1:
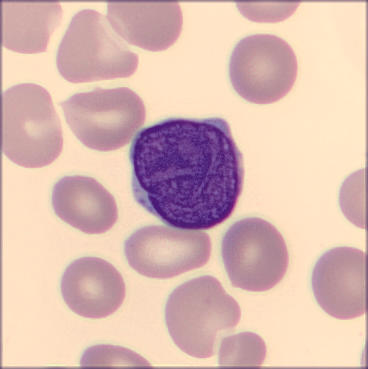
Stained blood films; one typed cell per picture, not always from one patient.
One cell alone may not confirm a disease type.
Sézary cell.
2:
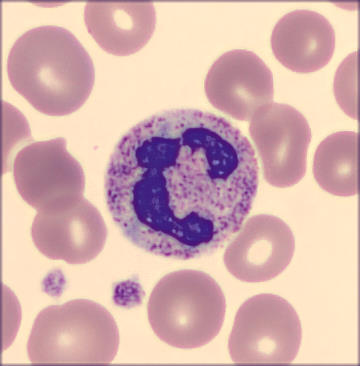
Neutrophil.
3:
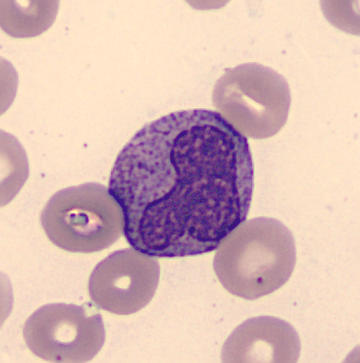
Metamyelocyte.
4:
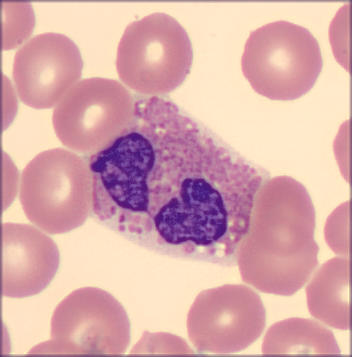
Eosinophil.
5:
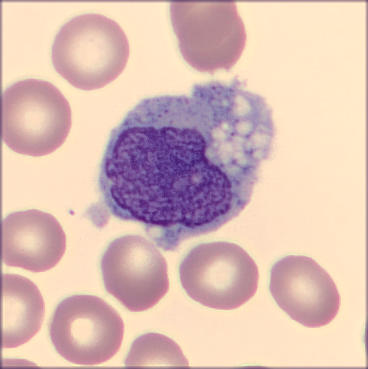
Monocyte.
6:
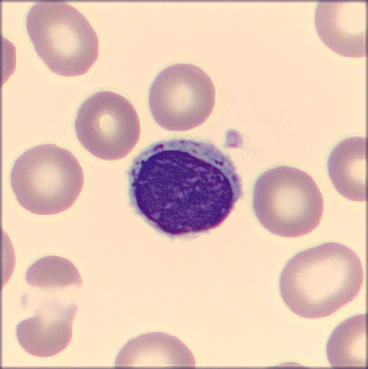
Large granular lymphocyte.
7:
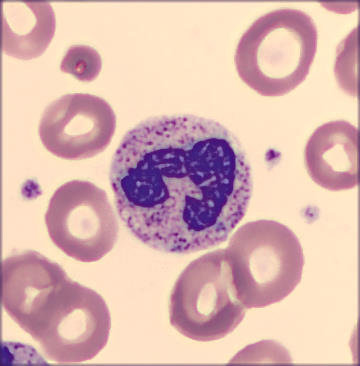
Neutrophil.
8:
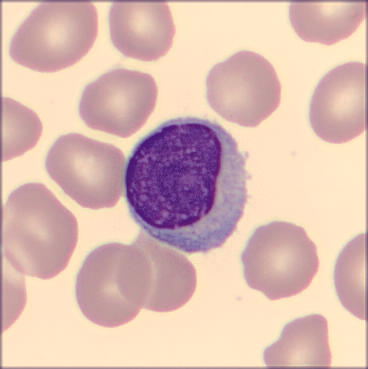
Lymphocyte.